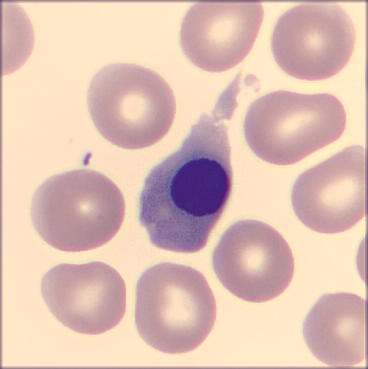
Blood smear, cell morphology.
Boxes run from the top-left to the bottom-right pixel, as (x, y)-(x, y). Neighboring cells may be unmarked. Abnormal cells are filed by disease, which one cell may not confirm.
(136, 119)-(232, 254): erythroblast